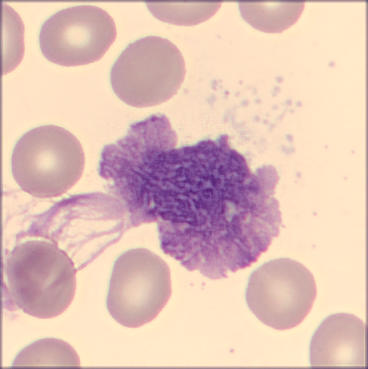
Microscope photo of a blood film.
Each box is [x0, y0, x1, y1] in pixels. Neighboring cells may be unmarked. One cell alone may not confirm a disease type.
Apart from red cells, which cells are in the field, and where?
Lysed cell: [117, 130, 284, 281]